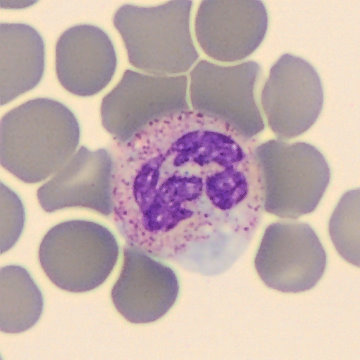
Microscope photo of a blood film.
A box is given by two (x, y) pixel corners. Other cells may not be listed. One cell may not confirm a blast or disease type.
Neutrophil: (107, 103)-(269, 279)